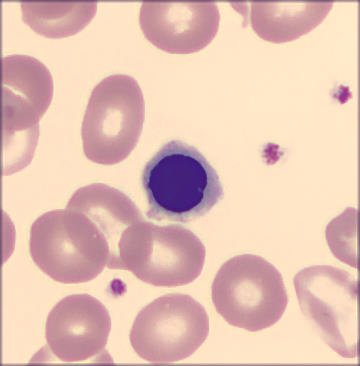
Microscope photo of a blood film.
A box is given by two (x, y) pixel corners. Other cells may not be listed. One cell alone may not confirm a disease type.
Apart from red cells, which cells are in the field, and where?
Erythroblast: (139, 138)-(223, 223)